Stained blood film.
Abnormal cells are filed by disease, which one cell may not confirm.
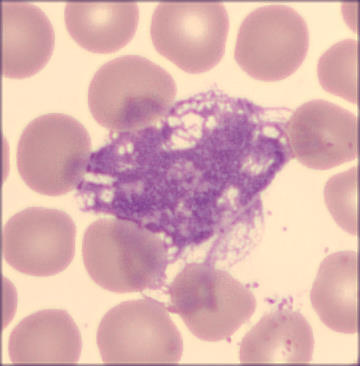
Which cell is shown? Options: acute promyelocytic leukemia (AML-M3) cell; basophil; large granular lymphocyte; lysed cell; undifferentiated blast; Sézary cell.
The cell is a lysed cell.